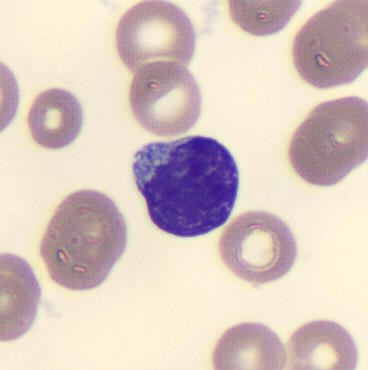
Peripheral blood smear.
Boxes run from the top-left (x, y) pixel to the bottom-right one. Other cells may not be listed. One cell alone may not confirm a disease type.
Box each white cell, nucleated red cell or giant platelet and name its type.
Lymphoblast: (130, 132) to (243, 239)